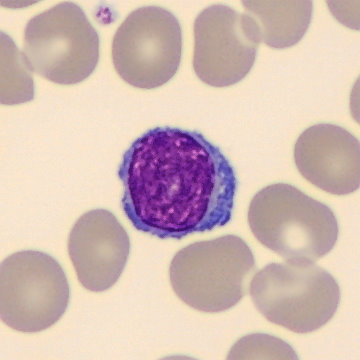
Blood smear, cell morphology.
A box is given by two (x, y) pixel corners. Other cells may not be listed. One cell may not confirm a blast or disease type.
(114, 123)-(240, 243): chronic lymphocytic leukemia cell